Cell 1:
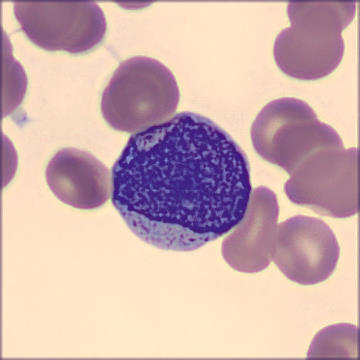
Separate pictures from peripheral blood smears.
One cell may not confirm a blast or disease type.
Acute promyelocytic leukemia (AML-M3) cell.
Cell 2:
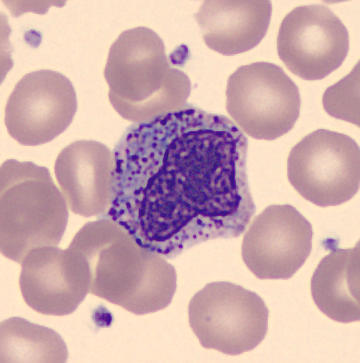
Metamyelocyte.
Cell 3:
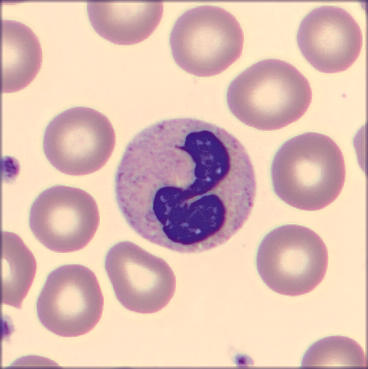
Neutrophil.